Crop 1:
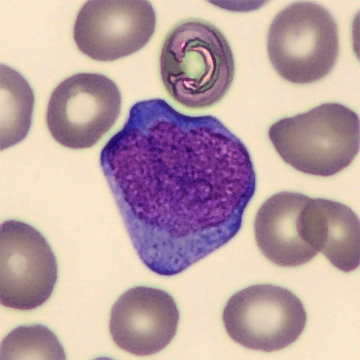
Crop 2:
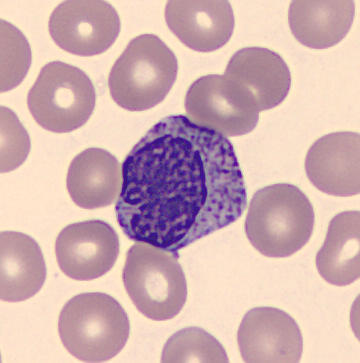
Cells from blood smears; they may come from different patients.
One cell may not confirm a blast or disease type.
Crop 1: myeloblast
Crop 2: metamyelocyte